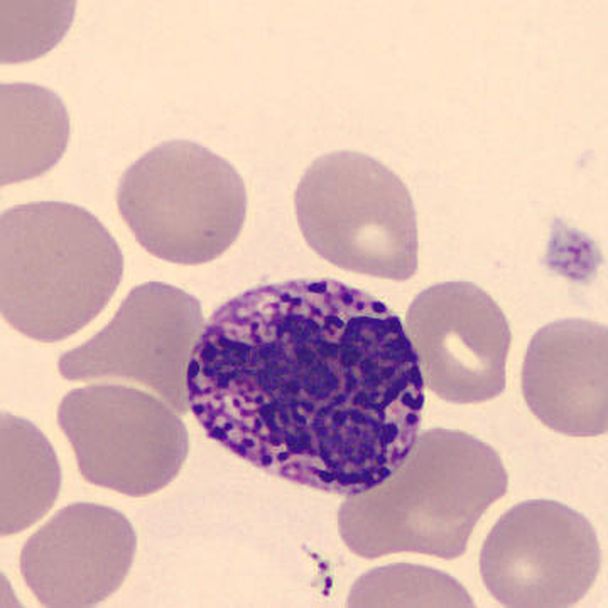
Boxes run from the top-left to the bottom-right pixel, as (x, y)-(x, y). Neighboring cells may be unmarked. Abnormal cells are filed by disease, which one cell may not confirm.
Blood smear, cell morphology.
(184, 274)-(423, 495): basophil